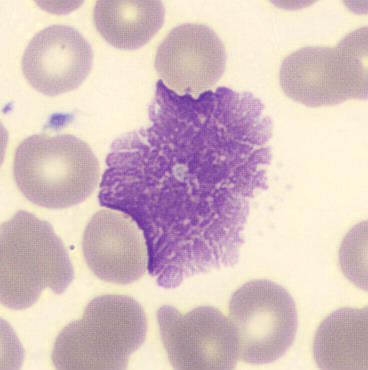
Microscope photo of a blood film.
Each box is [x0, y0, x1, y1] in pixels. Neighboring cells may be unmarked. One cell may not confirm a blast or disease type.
Lysed cell: [96, 76, 275, 289]